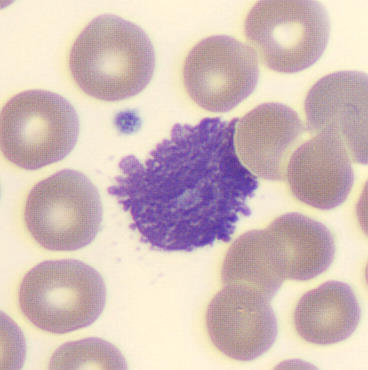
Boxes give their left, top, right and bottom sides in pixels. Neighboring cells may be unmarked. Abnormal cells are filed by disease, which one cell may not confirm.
Microscope photo of a blood film.
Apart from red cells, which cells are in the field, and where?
Lysed cell: left=107, top=117, right=258, bottom=256